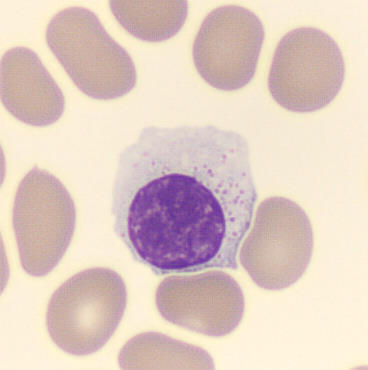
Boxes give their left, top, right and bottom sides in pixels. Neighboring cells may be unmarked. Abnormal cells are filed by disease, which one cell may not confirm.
Stained blood film.
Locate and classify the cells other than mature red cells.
Large granular lymphocyte: left=110, top=120, right=257, bottom=279